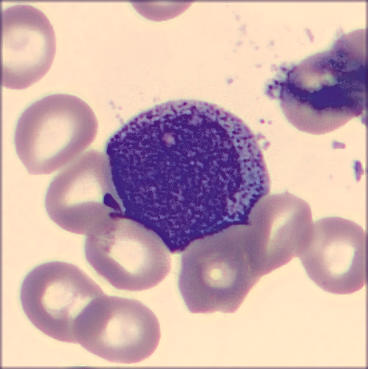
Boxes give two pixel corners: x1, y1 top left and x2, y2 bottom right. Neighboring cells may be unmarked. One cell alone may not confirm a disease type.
Microscope photo of a blood film.
x1=100 y1=98 x2=268 y2=253: myeloblast